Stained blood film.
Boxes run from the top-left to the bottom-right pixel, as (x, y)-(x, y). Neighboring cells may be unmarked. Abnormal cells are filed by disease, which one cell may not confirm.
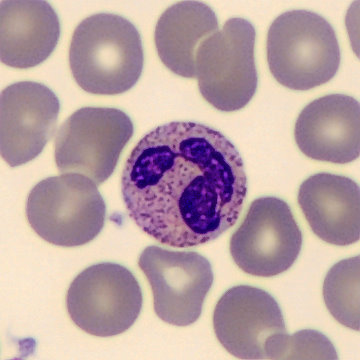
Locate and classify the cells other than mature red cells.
Neutrophil: (120, 117)-(251, 250)